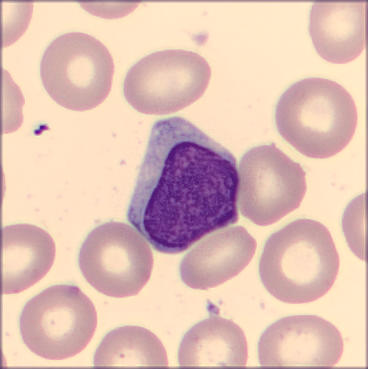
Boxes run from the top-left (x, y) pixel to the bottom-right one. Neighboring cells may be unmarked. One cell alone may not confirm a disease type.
Stained blood film.
Lymphocyte: (126, 116) to (240, 254)